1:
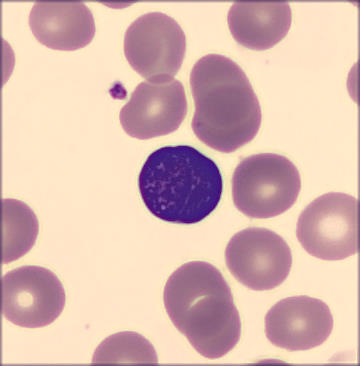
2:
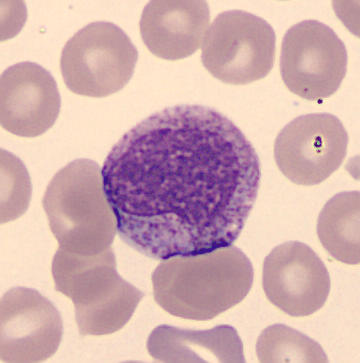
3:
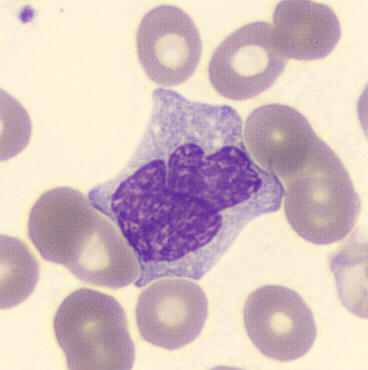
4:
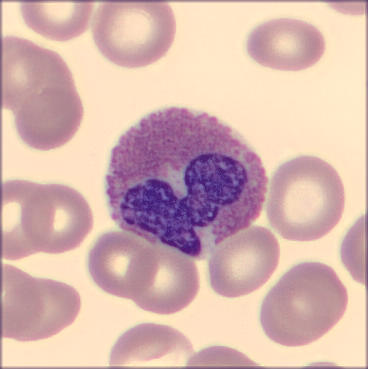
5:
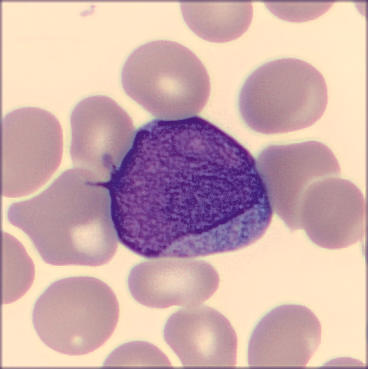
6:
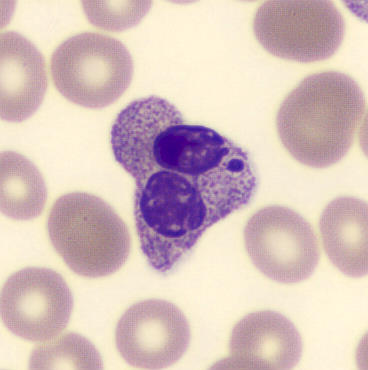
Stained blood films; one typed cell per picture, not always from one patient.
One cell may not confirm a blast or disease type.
1: follicular lymphoma cell
2: myelocyte
3: monocyte
4: eosinophil
5: myeloblast
6: neutrophil